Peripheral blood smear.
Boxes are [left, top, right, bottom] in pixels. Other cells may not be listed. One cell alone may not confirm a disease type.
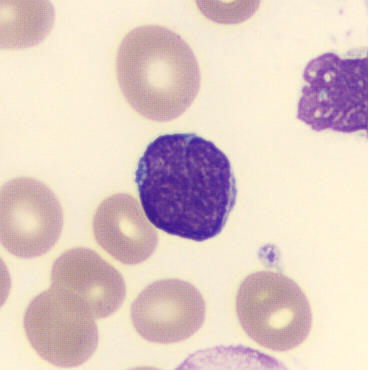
[133, 128, 240, 241]: mantle cell lymphoma cell